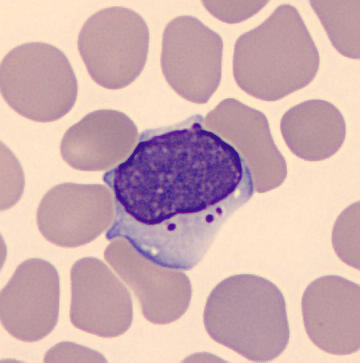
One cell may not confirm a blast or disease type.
Peripheral blood smear.
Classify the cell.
This is a large granular lymphocyte.